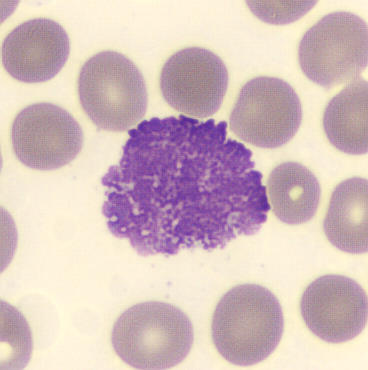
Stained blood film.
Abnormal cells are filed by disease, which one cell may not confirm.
Classified as a lysed cell.